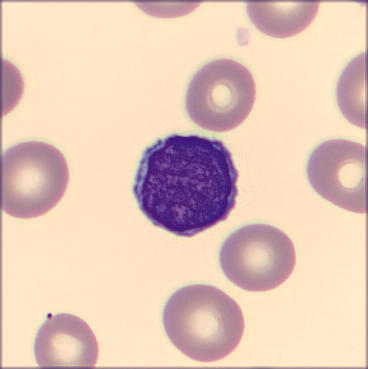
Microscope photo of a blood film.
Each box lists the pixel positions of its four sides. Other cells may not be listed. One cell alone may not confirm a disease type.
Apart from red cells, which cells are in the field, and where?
Lymphoblast: left=131, top=131, right=240, bottom=237